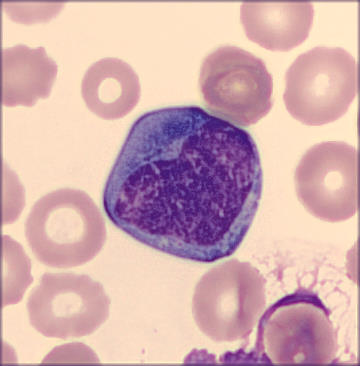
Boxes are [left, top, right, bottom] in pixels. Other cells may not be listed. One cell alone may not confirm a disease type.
Stained blood film.
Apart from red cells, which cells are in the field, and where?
Hyperbasophilic/activated lymphocyte: [99, 104, 265, 265]